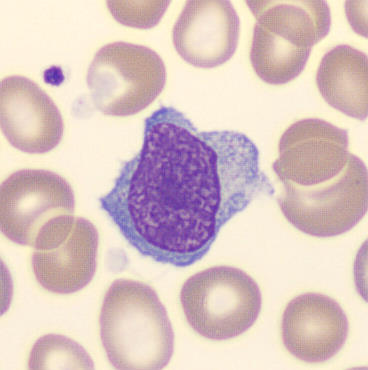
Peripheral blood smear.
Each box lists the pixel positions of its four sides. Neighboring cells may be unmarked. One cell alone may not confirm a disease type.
left=98, top=103, right=262, bottom=270: hyperbasophilic/activated lymphocyte